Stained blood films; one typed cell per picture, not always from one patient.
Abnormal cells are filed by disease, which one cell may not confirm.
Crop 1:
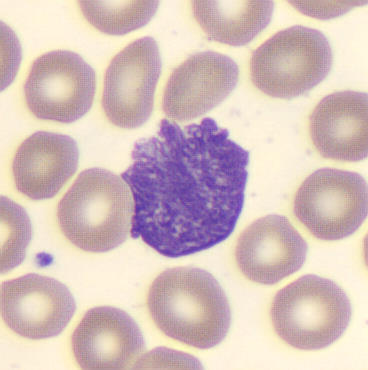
Lysed cell.
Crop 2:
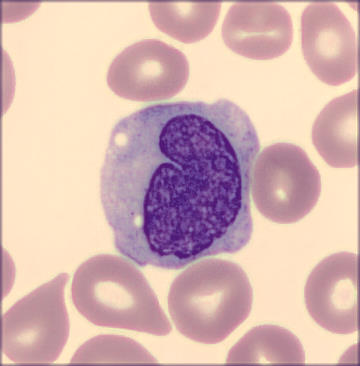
Monocyte.
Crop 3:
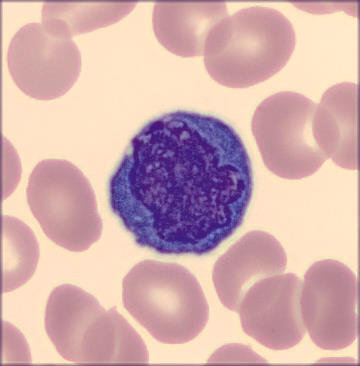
Hyperbasophilic/activated lymphocyte.